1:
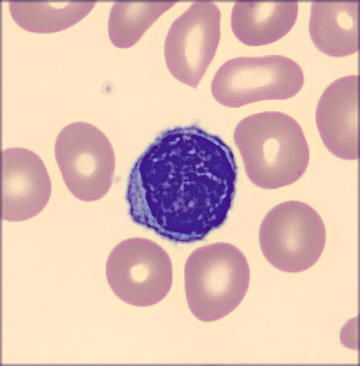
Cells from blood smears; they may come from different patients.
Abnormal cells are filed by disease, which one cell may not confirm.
Lymphocyte.
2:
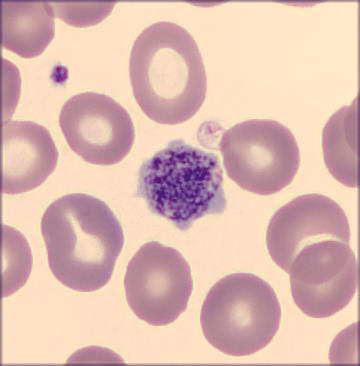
Giant platelet.
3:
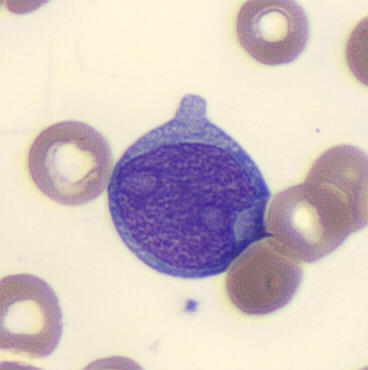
Myeloblast.
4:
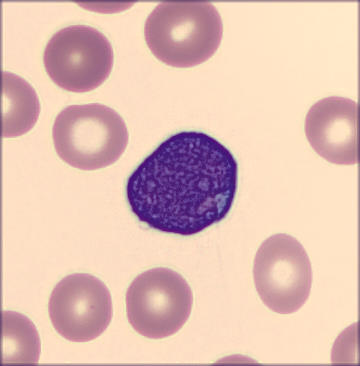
Lymphoblast.